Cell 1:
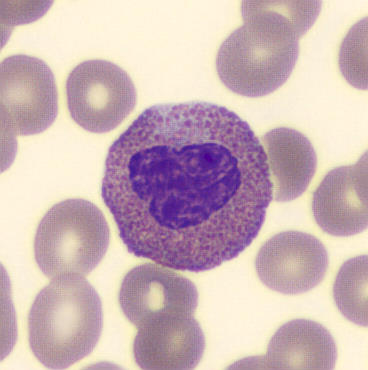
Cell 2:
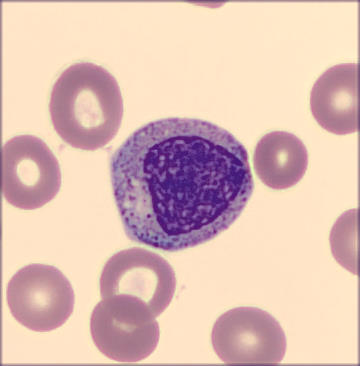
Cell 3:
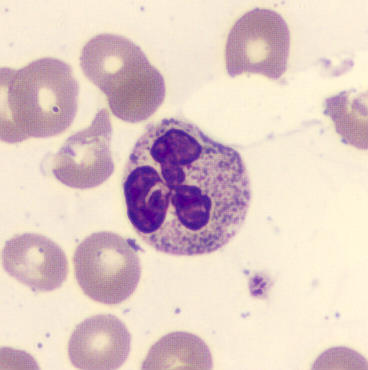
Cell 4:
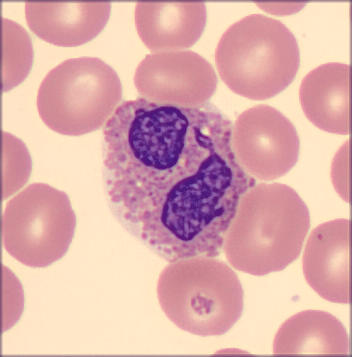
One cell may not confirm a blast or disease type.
Separate pictures from peripheral blood smears.
Cell 1: eosinophil
Cell 2: myelocyte
Cell 3: neutrophil
Cell 4: eosinophil